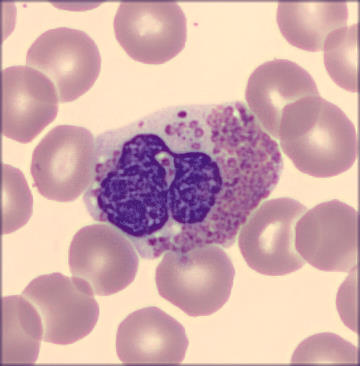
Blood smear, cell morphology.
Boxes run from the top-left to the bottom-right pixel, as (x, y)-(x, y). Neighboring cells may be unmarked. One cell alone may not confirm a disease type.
Eosinophil: (83, 99)-(283, 261)